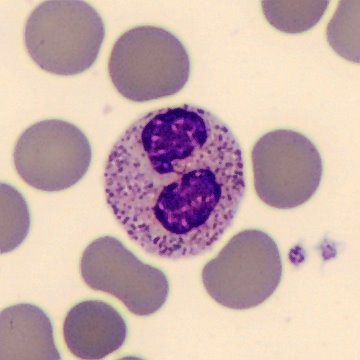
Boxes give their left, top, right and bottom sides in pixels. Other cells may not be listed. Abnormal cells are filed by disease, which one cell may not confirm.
Stained blood film.
Neutrophil: left=100, top=102, right=247, bottom=263